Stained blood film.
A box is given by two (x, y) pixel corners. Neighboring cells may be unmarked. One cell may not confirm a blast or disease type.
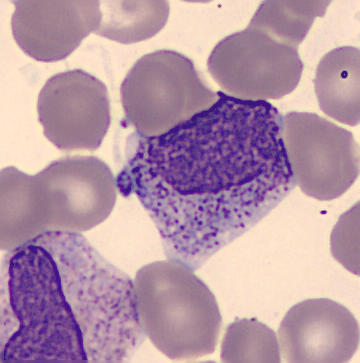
(117, 90)-(297, 271): promyelocyte